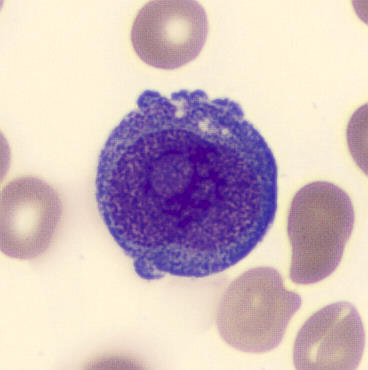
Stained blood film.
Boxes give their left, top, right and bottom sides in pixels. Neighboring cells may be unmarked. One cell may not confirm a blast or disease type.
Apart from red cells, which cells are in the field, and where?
Monoblast: left=91, top=82, right=281, bottom=284